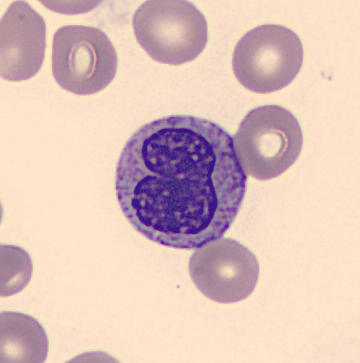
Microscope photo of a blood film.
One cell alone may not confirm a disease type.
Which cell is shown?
This is a metamyelocyte.